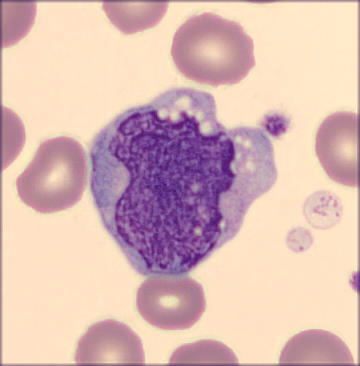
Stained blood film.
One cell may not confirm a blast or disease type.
Cell type: monocyte.